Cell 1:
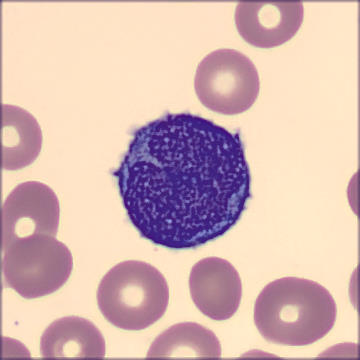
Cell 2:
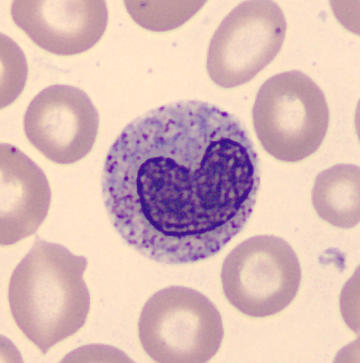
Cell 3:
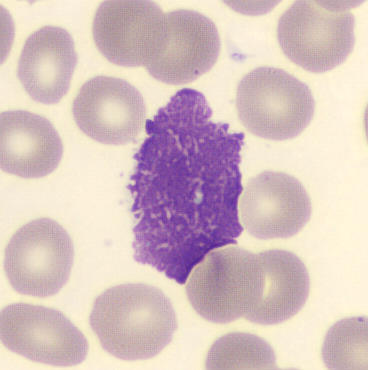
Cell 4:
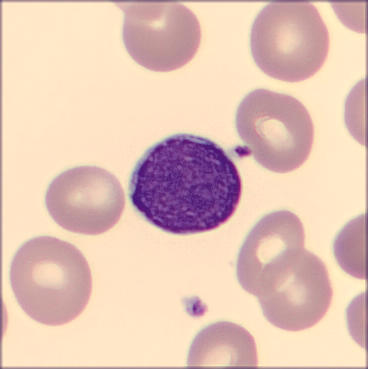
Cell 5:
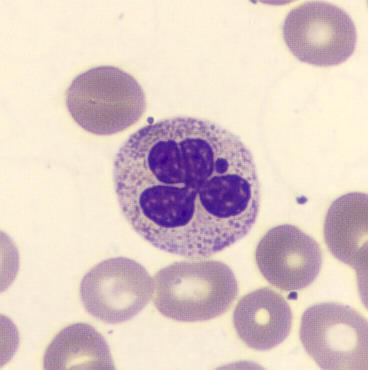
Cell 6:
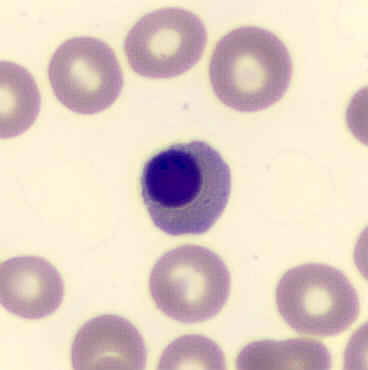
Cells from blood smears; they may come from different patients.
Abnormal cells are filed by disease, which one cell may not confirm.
Cell 1: acute promyelocytic leukemia (AML-M3) cell
Cell 2: metamyelocyte
Cell 3: lysed cell
Cell 4: lymphoblast
Cell 5: neutrophil
Cell 6: erythroblast